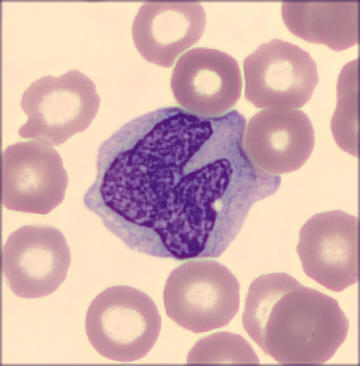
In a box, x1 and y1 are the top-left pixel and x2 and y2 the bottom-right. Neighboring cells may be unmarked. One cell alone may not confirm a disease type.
Microscope photo of a blood film.
x1=86 y1=102 x2=265 y2=260: monocyte